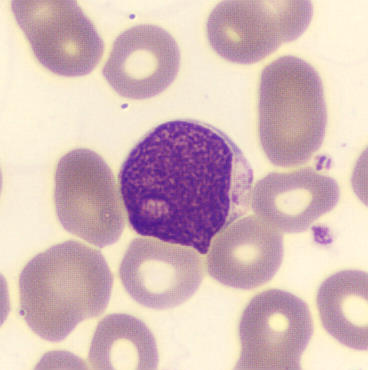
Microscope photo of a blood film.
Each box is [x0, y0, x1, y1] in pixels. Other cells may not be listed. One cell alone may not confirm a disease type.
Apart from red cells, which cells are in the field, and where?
Myeloblast: [115, 116, 251, 254]